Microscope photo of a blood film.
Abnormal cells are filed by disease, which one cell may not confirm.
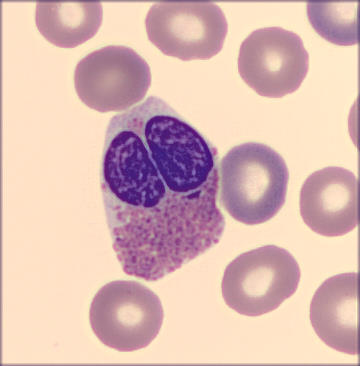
Cell type: eosinophil.